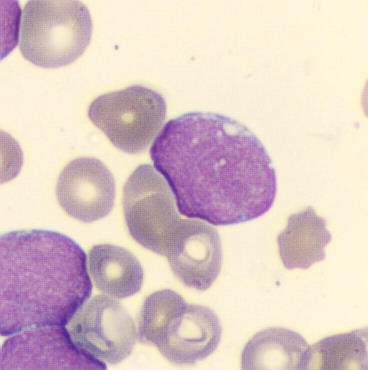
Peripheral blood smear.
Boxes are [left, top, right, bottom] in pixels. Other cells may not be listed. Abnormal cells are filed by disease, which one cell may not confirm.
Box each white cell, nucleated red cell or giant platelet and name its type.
Lymphoblast: [0, 224, 95, 341]
Lymphoblast: [149, 106, 280, 228]